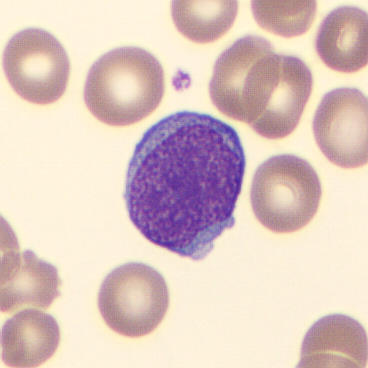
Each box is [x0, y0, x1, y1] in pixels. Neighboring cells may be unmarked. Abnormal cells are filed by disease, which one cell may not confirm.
Microscope photo of a blood film.
[121, 109, 250, 262]: acute promyelocytic leukemia (AML-M3) cell